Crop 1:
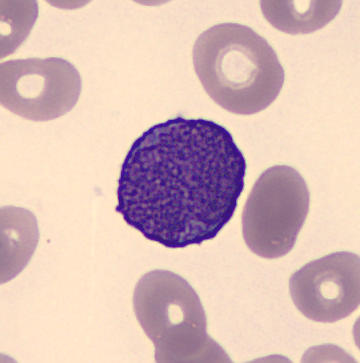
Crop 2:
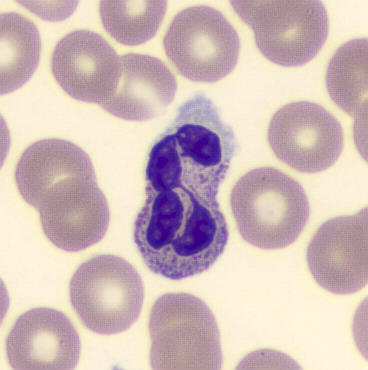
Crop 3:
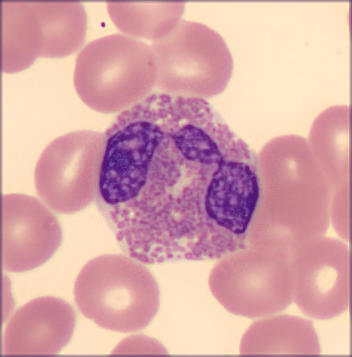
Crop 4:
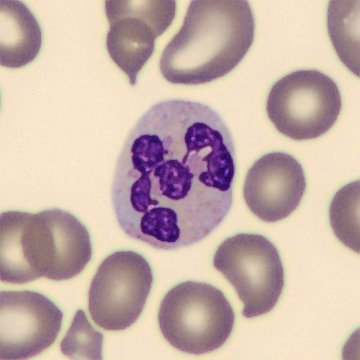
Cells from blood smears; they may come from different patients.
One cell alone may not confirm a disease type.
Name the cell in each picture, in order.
Crop 1: acute promyelocytic leukemia (AML-M3) cell
Crop 2: neutrophil
Crop 3: eosinophil
Crop 4: neutrophil